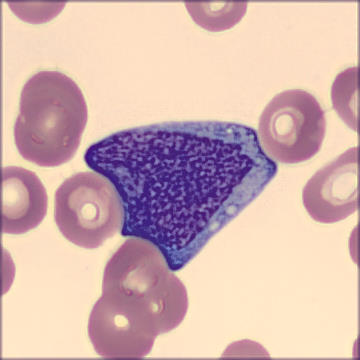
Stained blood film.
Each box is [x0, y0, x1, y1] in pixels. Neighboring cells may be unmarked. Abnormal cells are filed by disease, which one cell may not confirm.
Undifferentiated blast: [83, 116, 280, 271]